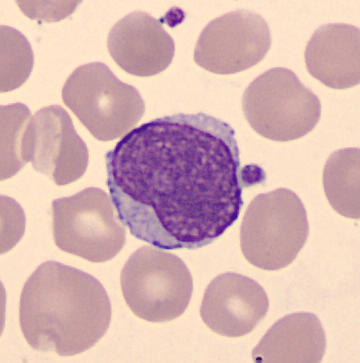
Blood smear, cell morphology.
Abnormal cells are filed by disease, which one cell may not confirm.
Cell type: mantle cell lymphoma cell.